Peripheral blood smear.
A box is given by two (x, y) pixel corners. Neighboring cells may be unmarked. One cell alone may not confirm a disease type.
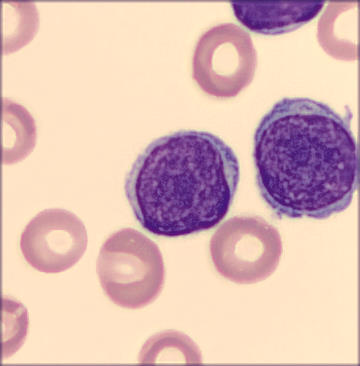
(124, 127)-(240, 237): chronic lymphocytic leukemia cell
(251, 96)-(355, 220): chronic lymphocytic leukemia cell